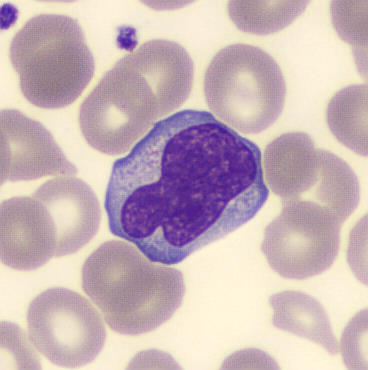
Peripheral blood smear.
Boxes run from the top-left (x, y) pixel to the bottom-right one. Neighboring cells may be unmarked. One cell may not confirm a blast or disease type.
Hyperbasophilic/activated lymphocyte: (104, 108) to (270, 265)